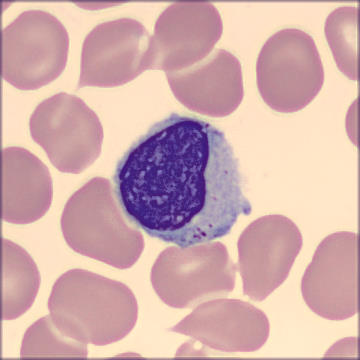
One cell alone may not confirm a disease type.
Blood smear, cell morphology.
Classified as a large granular lymphocyte.